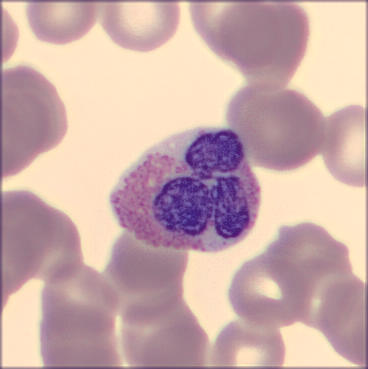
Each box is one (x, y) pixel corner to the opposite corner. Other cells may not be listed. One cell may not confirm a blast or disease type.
Peripheral blood smear.
Eosinophil: (108, 123) to (262, 256)